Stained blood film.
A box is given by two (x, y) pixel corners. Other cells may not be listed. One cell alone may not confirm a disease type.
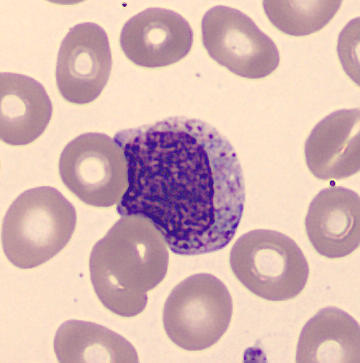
Myelocyte: (112, 114)-(247, 256)